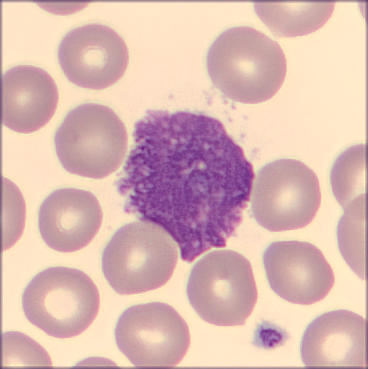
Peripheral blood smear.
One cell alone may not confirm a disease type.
The cell is a lysed cell.